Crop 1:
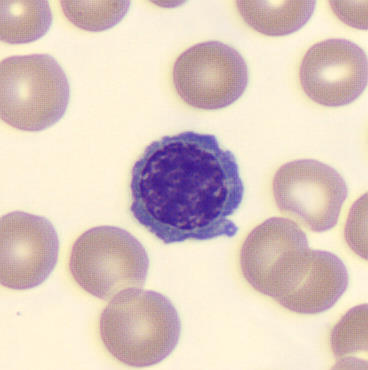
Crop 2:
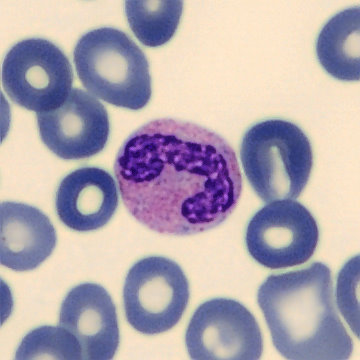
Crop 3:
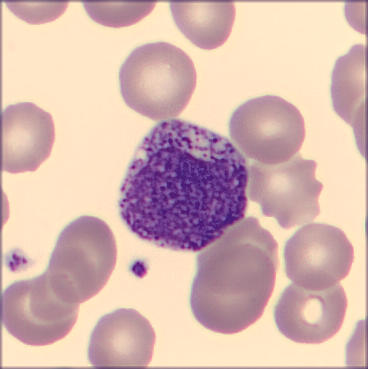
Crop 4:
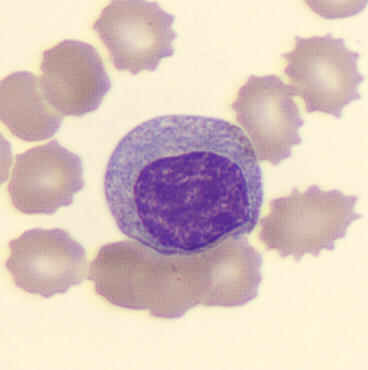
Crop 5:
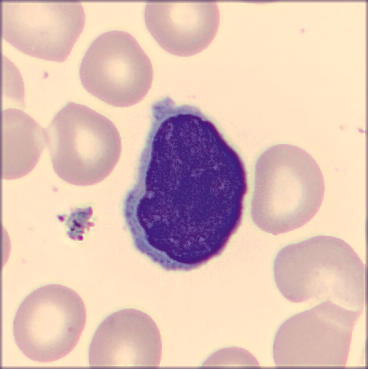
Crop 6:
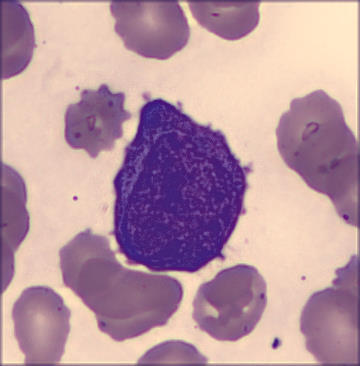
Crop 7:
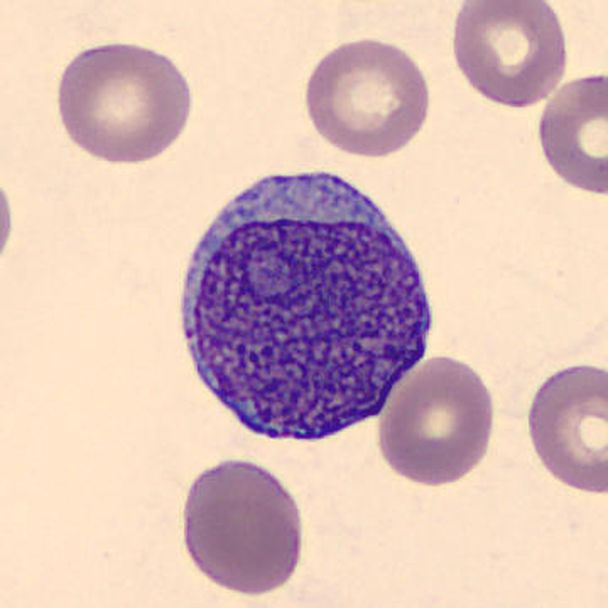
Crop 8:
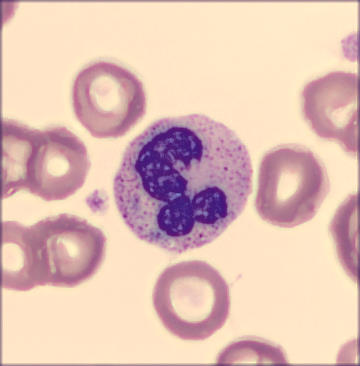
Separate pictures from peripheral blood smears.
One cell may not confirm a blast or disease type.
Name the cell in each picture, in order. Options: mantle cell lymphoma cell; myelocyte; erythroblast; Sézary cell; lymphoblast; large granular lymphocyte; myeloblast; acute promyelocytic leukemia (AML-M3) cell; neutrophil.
Crop 1: erythroblast
Crop 2: neutrophil
Crop 3: myelocyte
Crop 4: myelocyte
Crop 5: Sézary cell
Crop 6: acute promyelocytic leukemia (AML-M3) cell
Crop 7: myeloblast
Crop 8: neutrophil